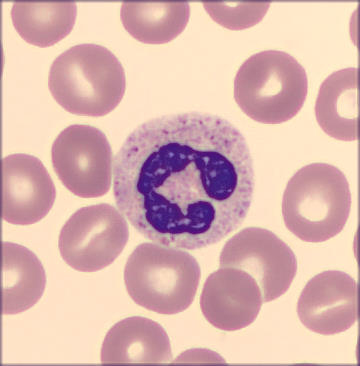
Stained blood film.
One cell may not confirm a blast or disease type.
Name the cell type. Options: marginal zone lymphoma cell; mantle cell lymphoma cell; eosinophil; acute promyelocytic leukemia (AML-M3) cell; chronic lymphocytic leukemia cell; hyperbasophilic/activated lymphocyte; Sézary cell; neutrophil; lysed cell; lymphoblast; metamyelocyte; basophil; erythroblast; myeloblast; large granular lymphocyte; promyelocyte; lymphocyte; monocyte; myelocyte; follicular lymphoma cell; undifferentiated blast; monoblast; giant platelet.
Neutrophil.